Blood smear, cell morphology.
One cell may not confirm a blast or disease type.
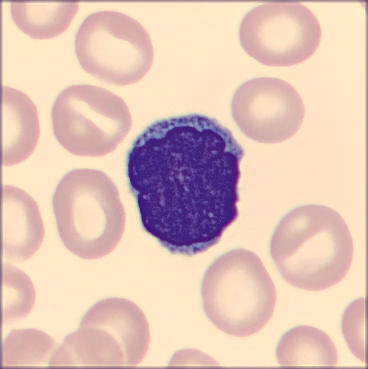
The cell is a Sézary cell.